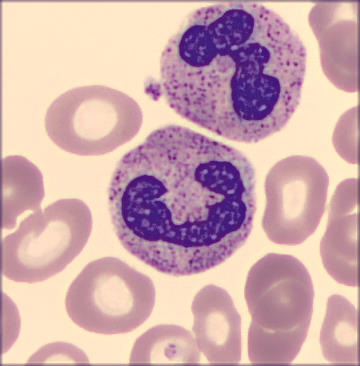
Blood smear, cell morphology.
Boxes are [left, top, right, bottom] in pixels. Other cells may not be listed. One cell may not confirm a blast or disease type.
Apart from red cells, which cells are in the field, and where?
Neutrophil: [107, 123, 258, 276]
Neutrophil: [157, 0, 306, 147]